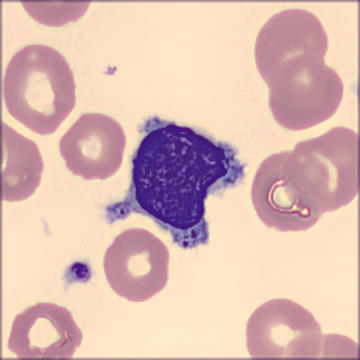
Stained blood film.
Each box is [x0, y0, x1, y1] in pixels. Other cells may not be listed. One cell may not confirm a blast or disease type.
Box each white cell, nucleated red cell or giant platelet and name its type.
Large granular lymphocyte: [128, 114, 244, 249]